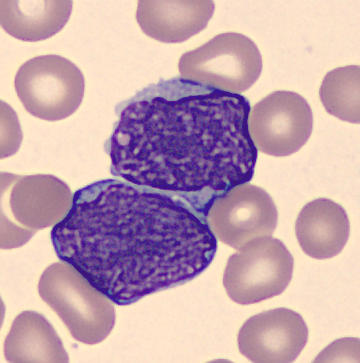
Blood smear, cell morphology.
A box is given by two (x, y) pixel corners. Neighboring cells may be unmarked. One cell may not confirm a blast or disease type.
Lymphoblast: (49, 176)-(216, 307)
Lymphoblast: (104, 74)-(256, 208)